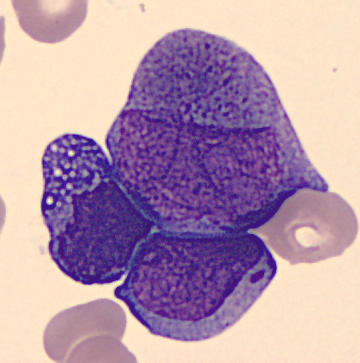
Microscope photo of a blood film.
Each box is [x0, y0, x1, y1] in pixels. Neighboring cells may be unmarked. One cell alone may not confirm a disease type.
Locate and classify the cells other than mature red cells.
3 cells are marked: myeloblast (2) and erythroblast (1).
Myeloblast: [38, 134, 149, 288]
Myeloblast: [116, 223, 275, 345]
Erythroblast: [120, 10, 360, 300]